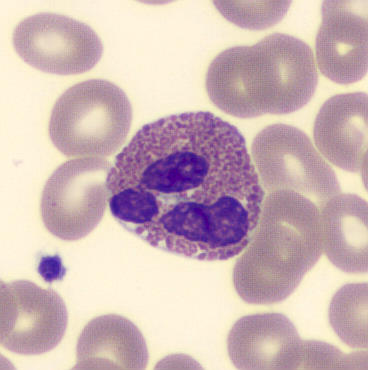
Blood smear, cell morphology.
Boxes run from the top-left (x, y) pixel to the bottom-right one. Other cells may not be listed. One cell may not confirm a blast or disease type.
(105, 106) to (264, 261): eosinophil